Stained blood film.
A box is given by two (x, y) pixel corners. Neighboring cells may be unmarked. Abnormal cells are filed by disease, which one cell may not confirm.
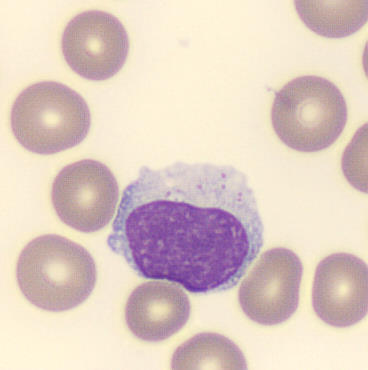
Large granular lymphocyte: (107, 158)-(265, 297)